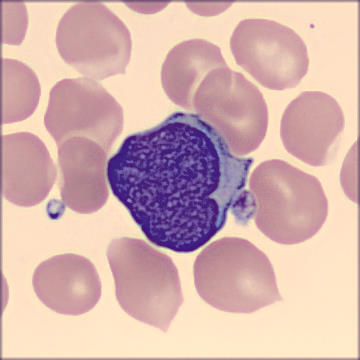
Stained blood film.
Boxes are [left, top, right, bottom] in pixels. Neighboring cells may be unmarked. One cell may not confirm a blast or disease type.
Myeloblast: [104, 112, 248, 254]